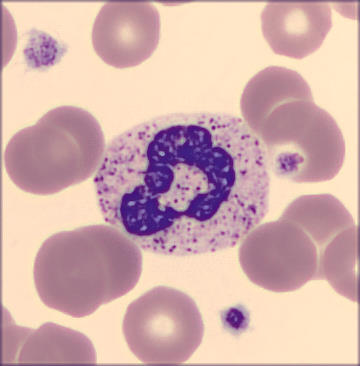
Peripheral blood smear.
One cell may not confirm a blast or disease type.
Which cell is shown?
Neutrophil.